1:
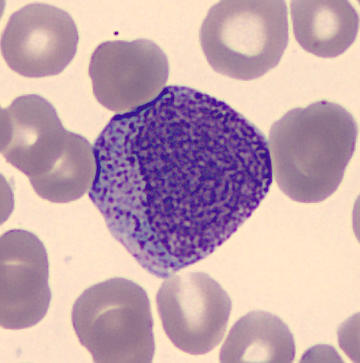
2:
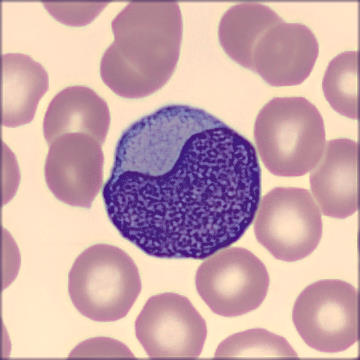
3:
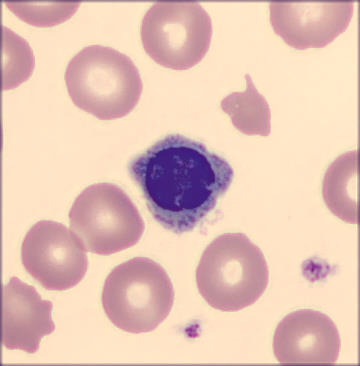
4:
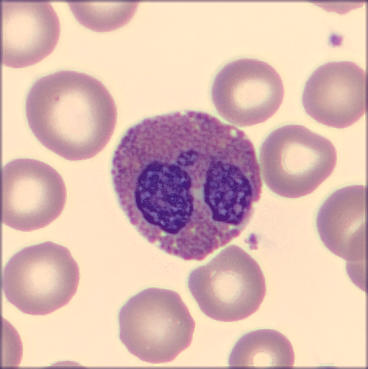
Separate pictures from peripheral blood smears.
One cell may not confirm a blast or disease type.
1: promyelocyte
2: myeloblast
3: erythroblast
4: eosinophil